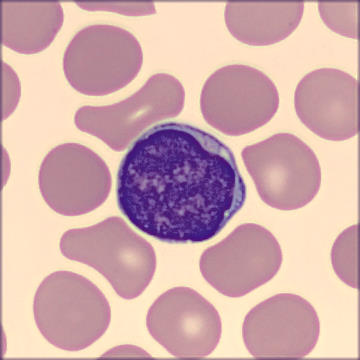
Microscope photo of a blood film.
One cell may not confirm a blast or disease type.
Chronic lymphocytic leukemia cell.